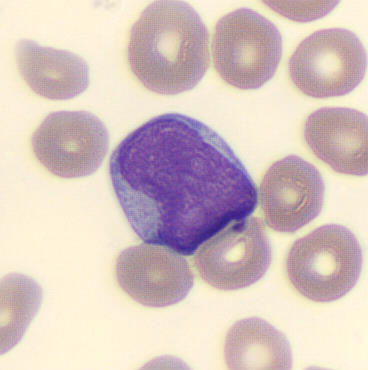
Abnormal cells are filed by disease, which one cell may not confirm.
Peripheral blood smear.
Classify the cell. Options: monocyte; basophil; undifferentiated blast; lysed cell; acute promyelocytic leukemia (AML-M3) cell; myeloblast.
This is a myeloblast.